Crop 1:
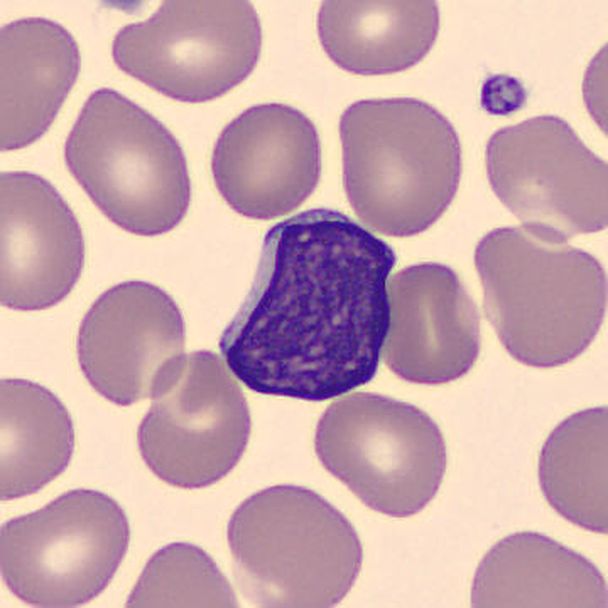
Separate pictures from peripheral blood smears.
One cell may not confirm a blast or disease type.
Chronic lymphocytic leukemia cell.
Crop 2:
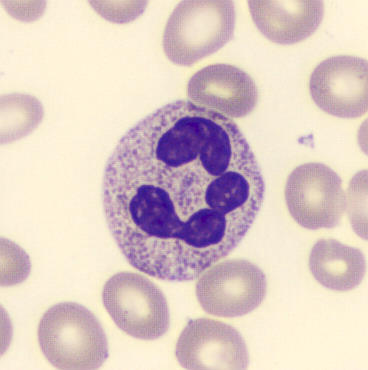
Neutrophil.